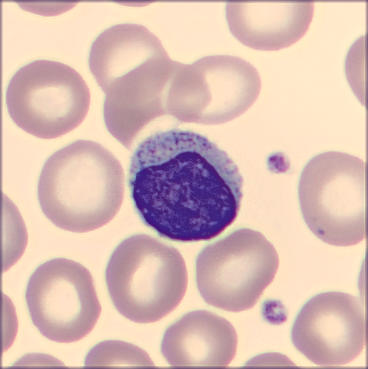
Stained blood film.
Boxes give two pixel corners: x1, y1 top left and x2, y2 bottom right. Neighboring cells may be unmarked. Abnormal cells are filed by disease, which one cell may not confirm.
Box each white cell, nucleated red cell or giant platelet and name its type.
Large granular lymphocyte: x1=128 y1=128 x2=243 y2=242